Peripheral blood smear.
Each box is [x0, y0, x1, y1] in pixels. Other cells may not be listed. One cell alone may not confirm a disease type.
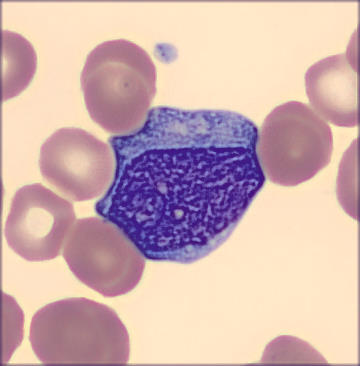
Myeloblast: [93, 104, 267, 265]